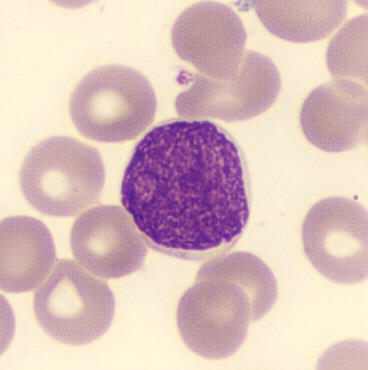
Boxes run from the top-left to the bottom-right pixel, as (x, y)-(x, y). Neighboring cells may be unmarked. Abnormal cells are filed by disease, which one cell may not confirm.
Blood smear, cell morphology.
Myeloblast or undifferentiated blast (labeled differently on repeated readings): (119, 118)-(254, 262)